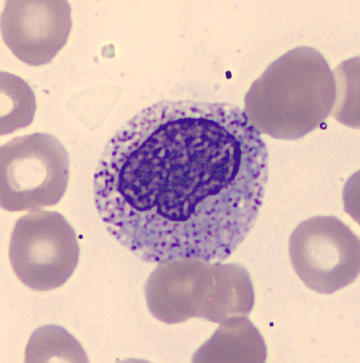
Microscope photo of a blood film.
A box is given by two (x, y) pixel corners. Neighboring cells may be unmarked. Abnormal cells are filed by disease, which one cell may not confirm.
Metamyelocyte: (89, 94)-(271, 270)